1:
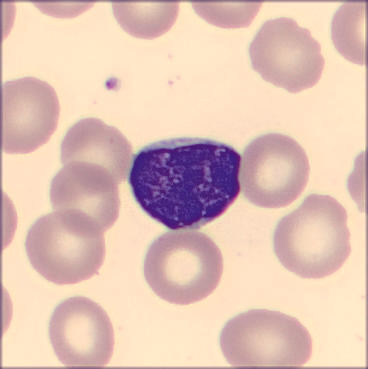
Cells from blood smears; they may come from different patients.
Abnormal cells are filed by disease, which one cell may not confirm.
Chronic lymphocytic leukemia cell.
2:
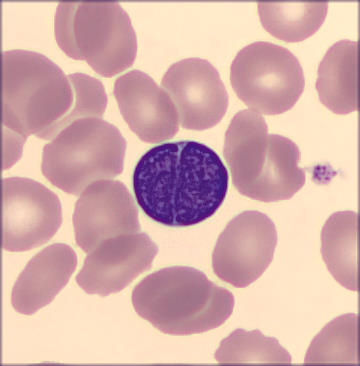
Lymphoblast.